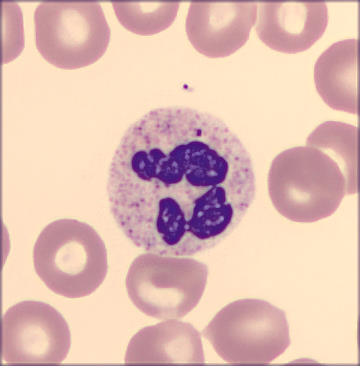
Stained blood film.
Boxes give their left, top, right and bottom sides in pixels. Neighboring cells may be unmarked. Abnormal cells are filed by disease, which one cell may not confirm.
left=105, top=103, right=256, bottom=257: neutrophil